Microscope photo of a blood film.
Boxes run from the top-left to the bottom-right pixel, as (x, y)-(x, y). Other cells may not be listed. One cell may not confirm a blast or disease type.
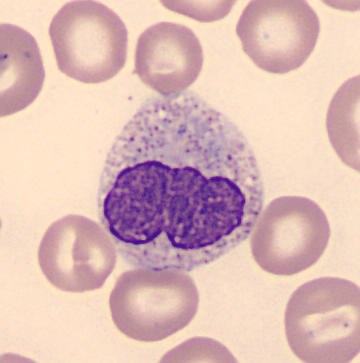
Metamyelocyte: (95, 89)-(264, 276)